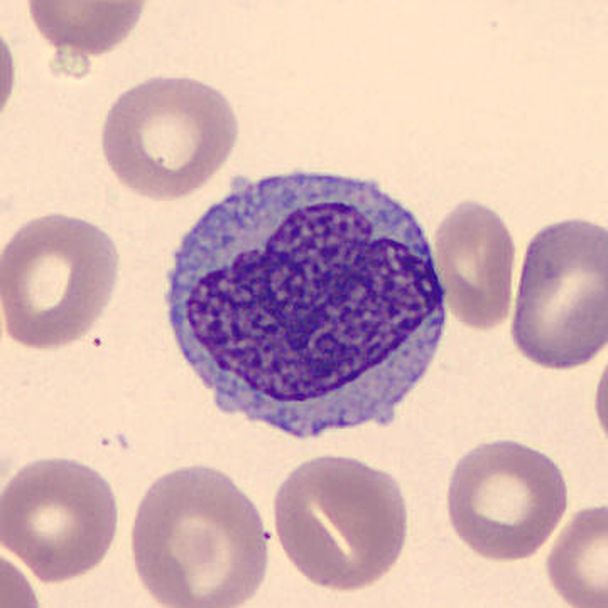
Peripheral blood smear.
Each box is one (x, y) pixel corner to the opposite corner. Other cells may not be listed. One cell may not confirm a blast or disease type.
(165, 165) to (451, 440): monoblast